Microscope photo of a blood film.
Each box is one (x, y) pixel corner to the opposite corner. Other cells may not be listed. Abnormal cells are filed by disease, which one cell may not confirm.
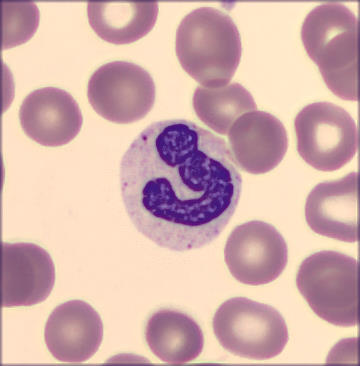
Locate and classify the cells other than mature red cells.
Neutrophil: (118, 118) to (242, 253)